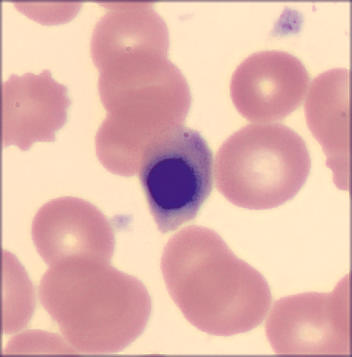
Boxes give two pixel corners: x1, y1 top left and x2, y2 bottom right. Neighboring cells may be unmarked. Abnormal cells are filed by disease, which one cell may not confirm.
Peripheral blood smear.
Erythroblast: x1=140 y1=128 x2=212 y2=231